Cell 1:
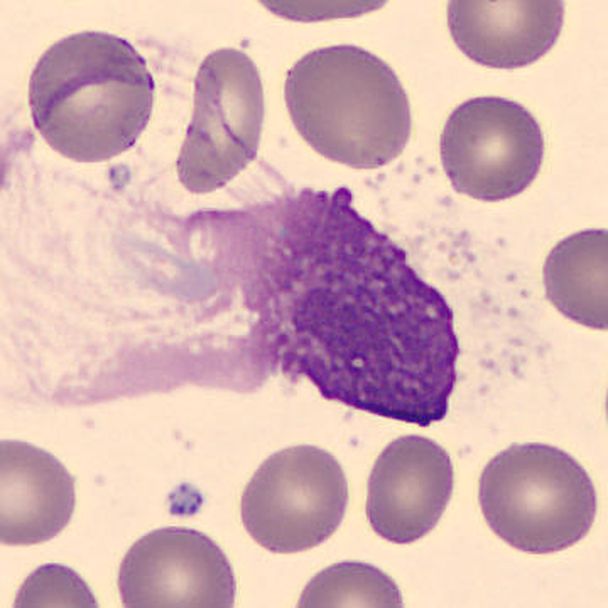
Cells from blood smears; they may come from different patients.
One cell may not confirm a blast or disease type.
Lysed cell.
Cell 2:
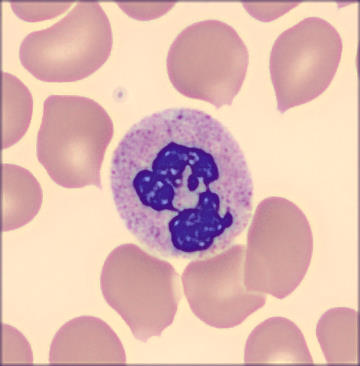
Neutrophil.
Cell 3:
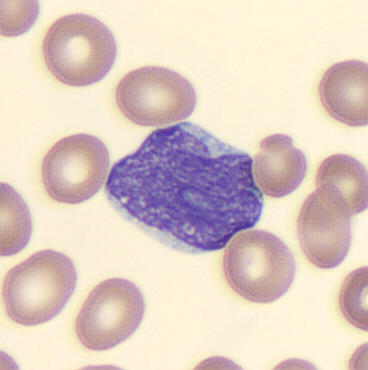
Lymphoblast.
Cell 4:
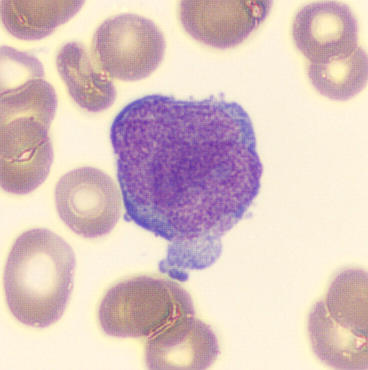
Acute promyelocytic leukemia (AML-M3) cell.
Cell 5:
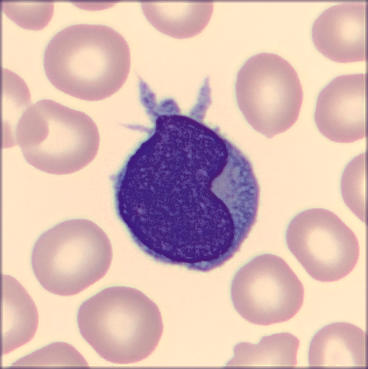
Sézary cell.
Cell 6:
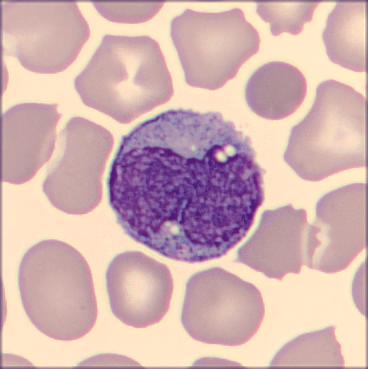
Monocyte.